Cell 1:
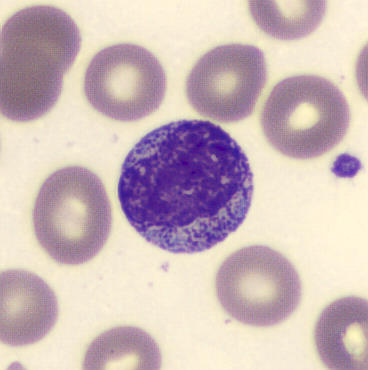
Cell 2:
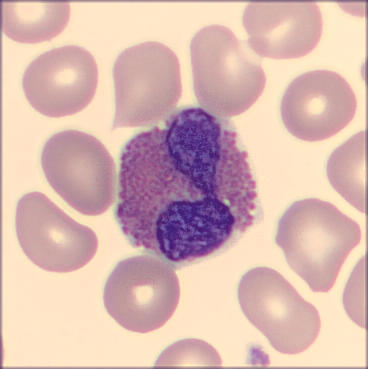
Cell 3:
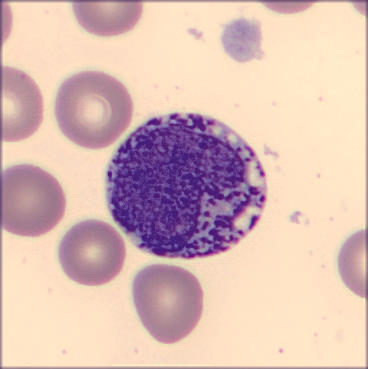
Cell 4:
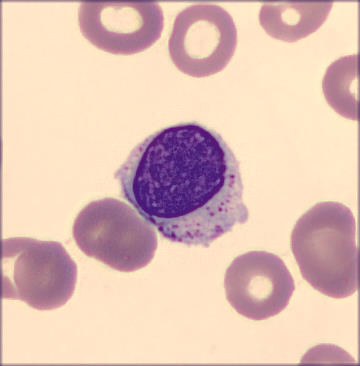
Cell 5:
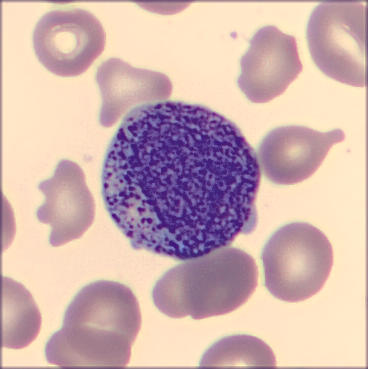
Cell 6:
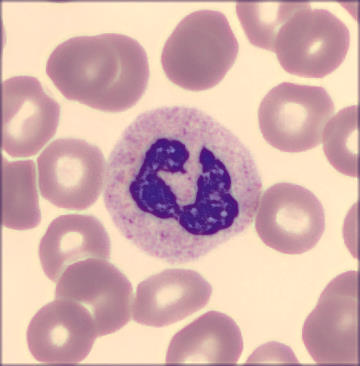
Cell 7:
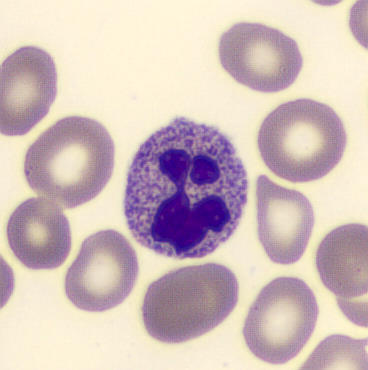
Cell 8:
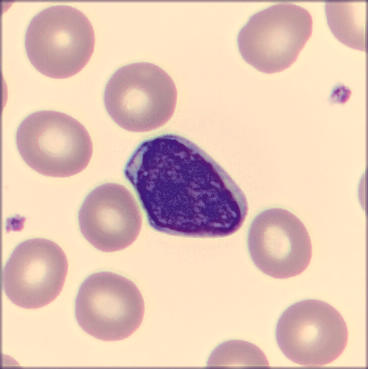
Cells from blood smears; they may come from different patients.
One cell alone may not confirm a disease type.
Cell 1: myelocyte
Cell 2: eosinophil
Cell 3: basophil
Cell 4: large granular lymphocyte
Cell 5: myelocyte
Cell 6: neutrophil
Cell 7: neutrophil
Cell 8: chronic lymphocytic leukemia cell